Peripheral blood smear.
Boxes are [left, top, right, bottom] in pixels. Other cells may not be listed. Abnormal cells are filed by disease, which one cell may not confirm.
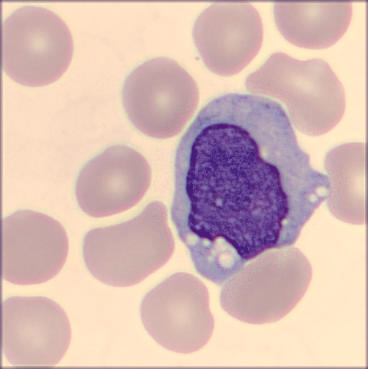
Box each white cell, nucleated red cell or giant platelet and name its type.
Monocyte: [168, 90, 322, 285]